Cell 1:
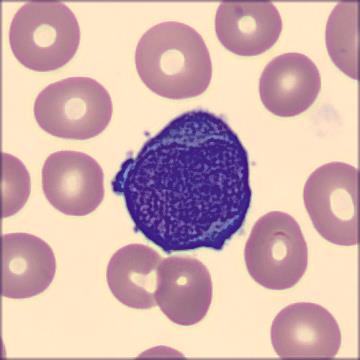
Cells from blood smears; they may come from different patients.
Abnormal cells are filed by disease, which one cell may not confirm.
Acute promyelocytic leukemia (AML-M3) cell.
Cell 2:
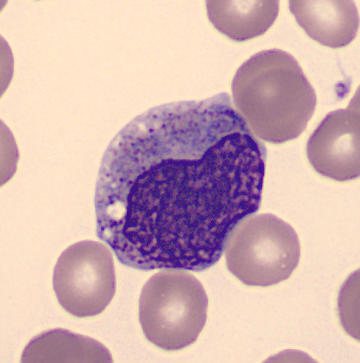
Monocyte.
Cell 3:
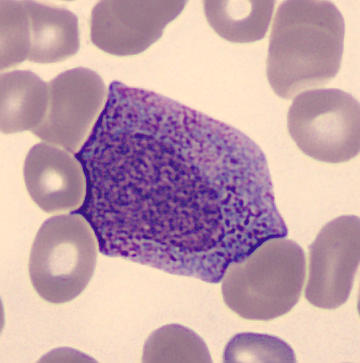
Promyelocyte.
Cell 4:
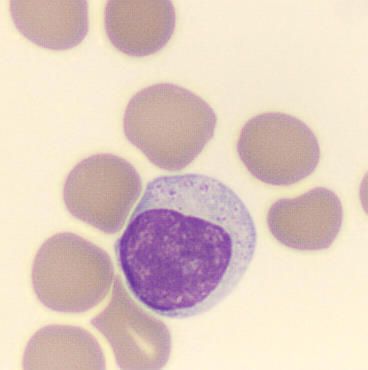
Large granular lymphocyte.
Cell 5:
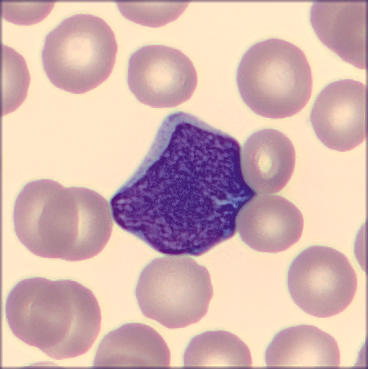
Lymphoblast.
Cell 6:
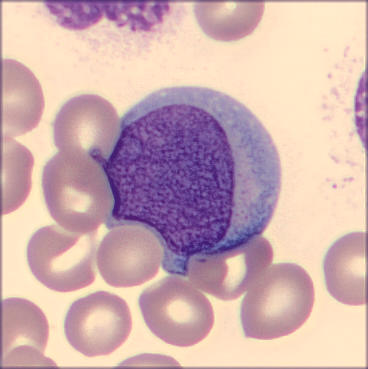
Monoblast.
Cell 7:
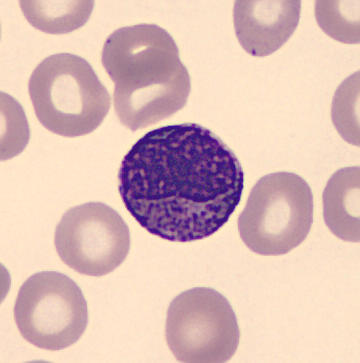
Metamyelocyte.
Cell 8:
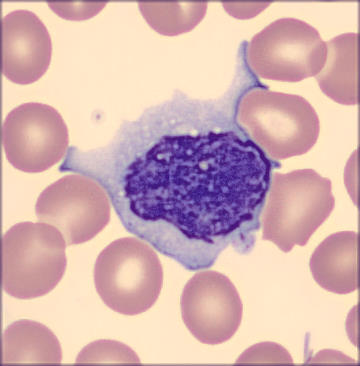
Marginal zone lymphoma cell.